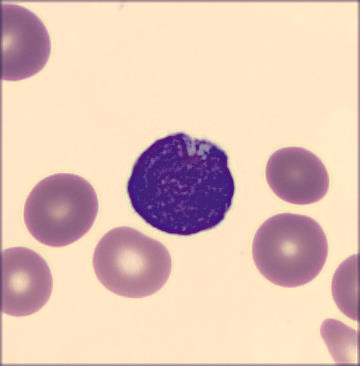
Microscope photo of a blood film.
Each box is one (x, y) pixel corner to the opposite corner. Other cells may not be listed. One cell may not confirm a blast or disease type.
(125, 131) to (236, 236): follicular lymphoma cell